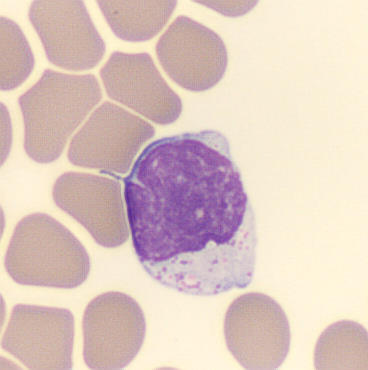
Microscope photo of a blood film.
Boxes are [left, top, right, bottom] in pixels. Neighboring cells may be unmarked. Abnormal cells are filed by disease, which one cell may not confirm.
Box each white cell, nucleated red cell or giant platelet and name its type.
Large granular lymphocyte: [122, 129, 261, 298]